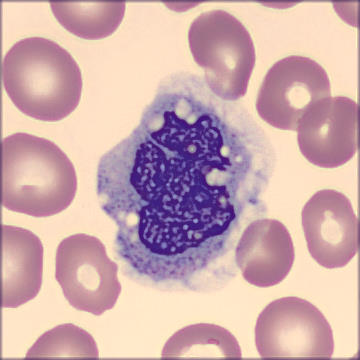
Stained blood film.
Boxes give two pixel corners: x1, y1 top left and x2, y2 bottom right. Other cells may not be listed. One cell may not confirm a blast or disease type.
x1=95 y1=70 x2=274 y2=299: monocyte